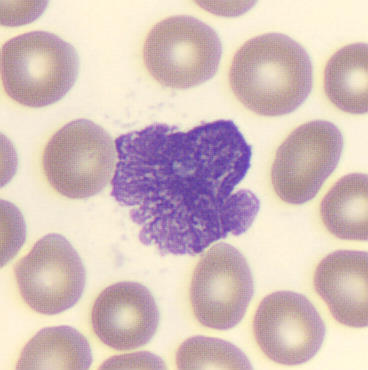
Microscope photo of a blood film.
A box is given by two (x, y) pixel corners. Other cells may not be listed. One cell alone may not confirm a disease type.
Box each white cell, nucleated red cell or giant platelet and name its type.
Lysed cell: (105, 116)-(260, 260)